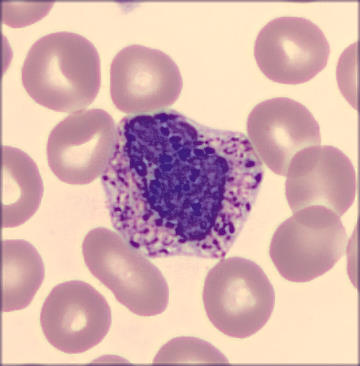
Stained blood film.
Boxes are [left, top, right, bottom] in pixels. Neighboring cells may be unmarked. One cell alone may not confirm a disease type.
Basophil: [100, 106, 263, 258]